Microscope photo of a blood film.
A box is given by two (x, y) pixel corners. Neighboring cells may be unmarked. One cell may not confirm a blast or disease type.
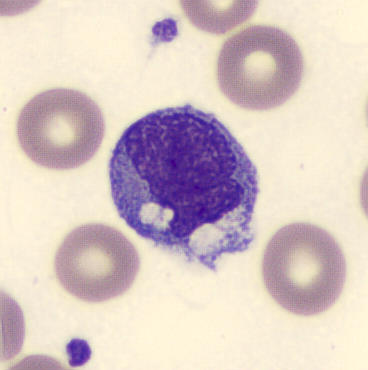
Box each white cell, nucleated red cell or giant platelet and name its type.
Monocyte: (105, 102)-(261, 272)